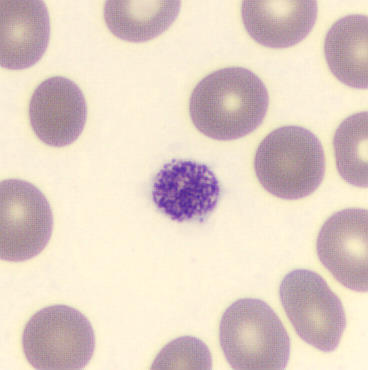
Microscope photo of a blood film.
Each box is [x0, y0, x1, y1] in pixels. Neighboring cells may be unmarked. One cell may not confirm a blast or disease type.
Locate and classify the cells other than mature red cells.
Giant platelet: [148, 147, 228, 229]